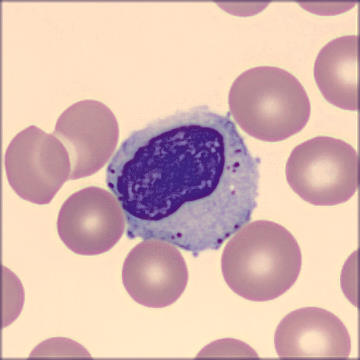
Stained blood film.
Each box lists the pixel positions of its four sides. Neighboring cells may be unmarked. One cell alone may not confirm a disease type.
Large granular lymphocyte: left=106, top=105, right=260, bottom=256